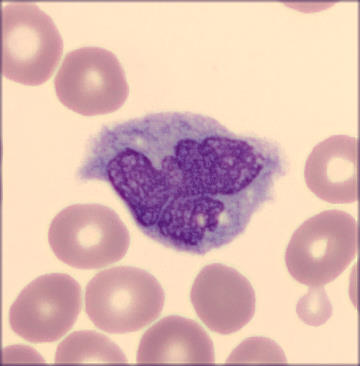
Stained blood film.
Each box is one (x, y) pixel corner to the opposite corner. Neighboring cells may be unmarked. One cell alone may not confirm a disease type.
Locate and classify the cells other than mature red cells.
Monocyte: (79, 105) to (285, 256)